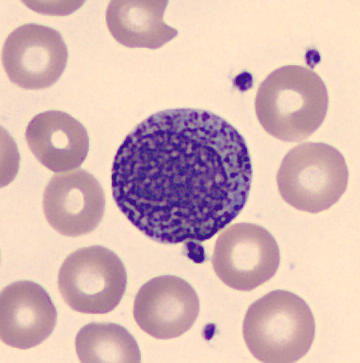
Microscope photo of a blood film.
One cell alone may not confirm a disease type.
This is a myelocyte.